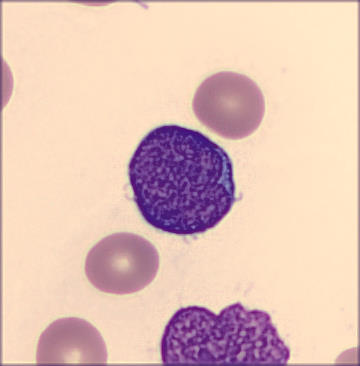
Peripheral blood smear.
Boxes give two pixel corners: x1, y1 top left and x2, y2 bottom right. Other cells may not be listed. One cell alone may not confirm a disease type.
x1=125 y1=122 x2=239 y2=237: lymphoblast